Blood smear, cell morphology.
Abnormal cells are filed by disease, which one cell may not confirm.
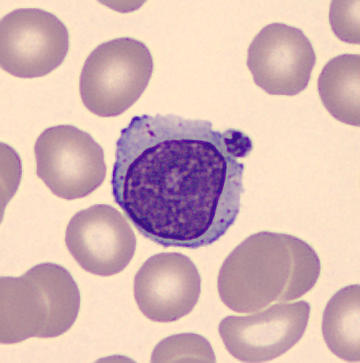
Cell type: large granular lymphocyte.